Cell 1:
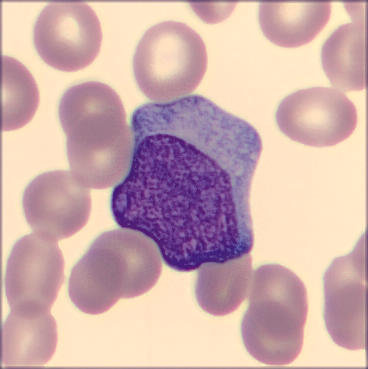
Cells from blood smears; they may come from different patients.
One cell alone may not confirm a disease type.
Myeloblast.
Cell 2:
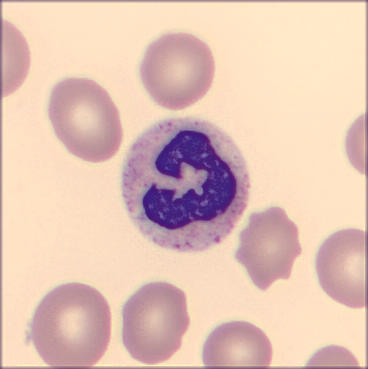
Neutrophil.
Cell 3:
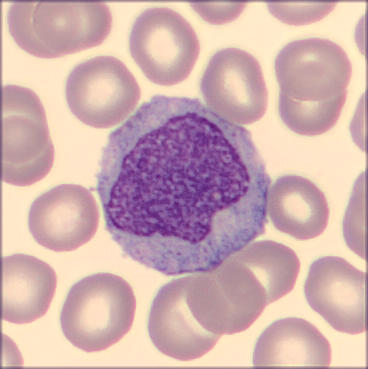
Monocyte.
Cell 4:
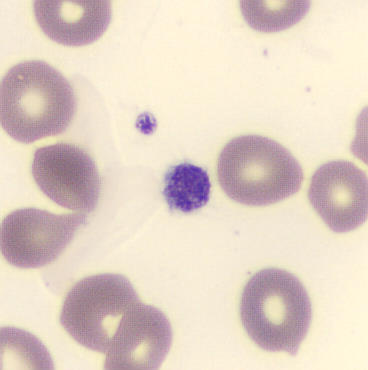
Giant platelet.